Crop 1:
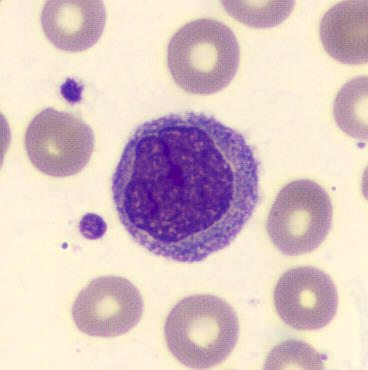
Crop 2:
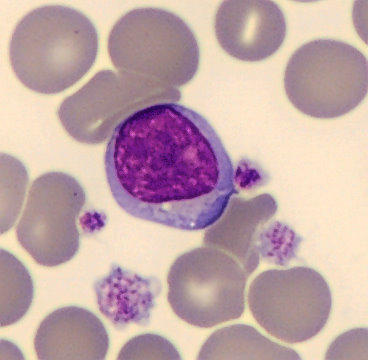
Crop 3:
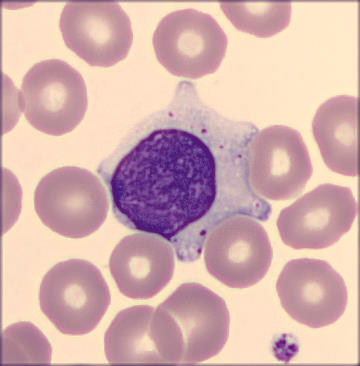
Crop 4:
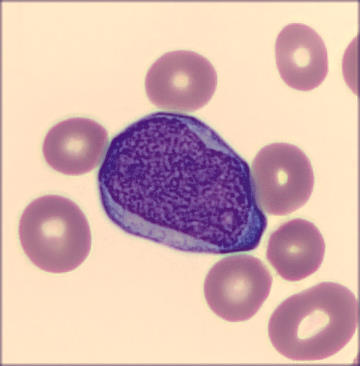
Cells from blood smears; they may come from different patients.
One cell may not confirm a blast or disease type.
Crop 1: monocyte
Crop 2: hyperbasophilic/activated lymphocyte
Crop 3: large granular lymphocyte
Crop 4: lymphoblast